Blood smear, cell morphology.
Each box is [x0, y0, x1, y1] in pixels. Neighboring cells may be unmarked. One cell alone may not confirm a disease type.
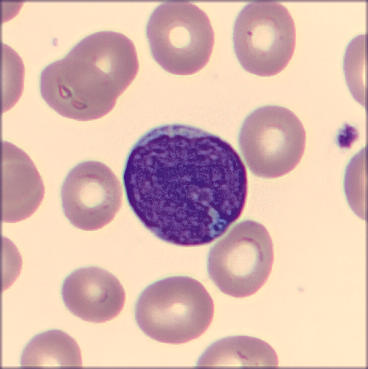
[120, 122, 248, 248]: lymphoblast